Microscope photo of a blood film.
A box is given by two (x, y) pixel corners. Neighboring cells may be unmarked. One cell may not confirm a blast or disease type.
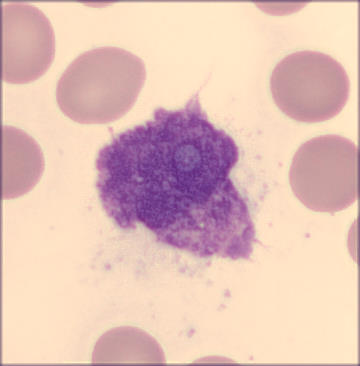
(95, 101)-(256, 262): lysed cell